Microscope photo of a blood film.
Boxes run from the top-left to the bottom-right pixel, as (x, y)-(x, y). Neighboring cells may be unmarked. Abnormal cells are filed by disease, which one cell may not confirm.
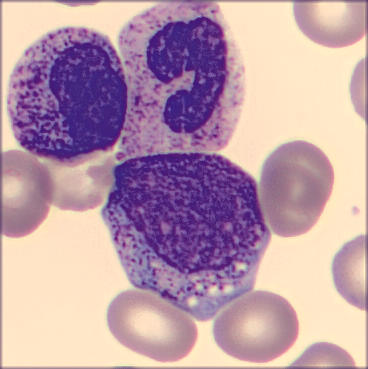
3 cells are marked: myelocyte (1), promyelocyte (1) and neutrophil (1).
(8, 19)-(115, 161): myelocyte
(98, 149)-(273, 320): promyelocyte
(110, 6)-(246, 146): neutrophil